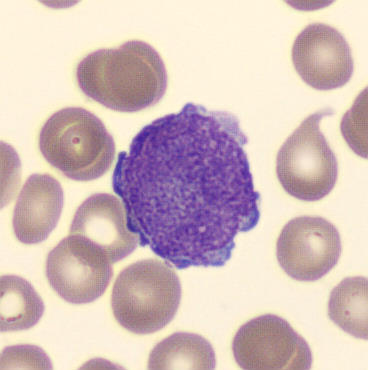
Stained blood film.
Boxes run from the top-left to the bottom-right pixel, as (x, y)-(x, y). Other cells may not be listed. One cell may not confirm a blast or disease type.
(110, 102)-(263, 272): acute promyelocytic leukemia (AML-M3) cell